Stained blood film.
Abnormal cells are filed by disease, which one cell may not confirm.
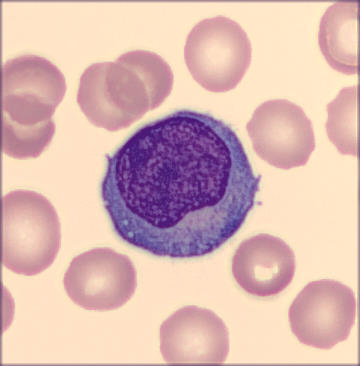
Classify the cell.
Hyperbasophilic/activated lymphocyte.